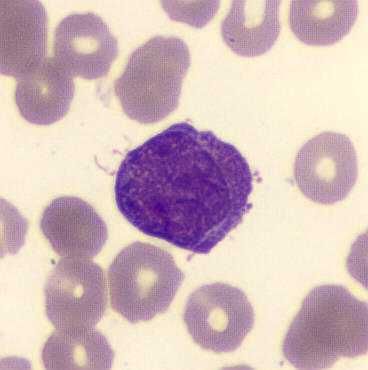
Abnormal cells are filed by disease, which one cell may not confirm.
Microscope photo of a blood film.
Classified as an acute promyelocytic leukemia (AML-M3) cell.